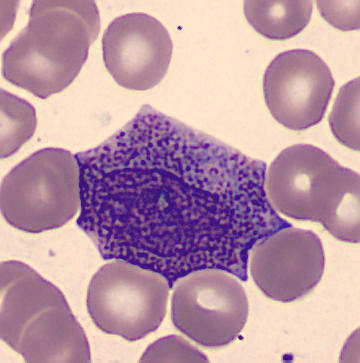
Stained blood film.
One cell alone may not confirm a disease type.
Cell type: promyelocyte.